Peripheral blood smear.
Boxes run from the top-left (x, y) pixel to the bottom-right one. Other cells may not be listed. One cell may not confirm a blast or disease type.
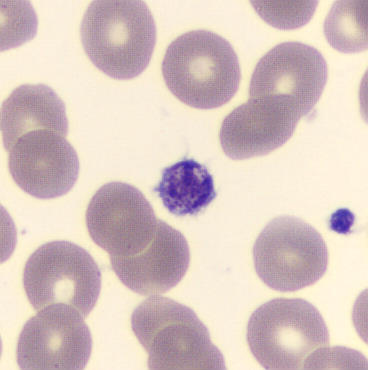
Giant platelet: (149, 159) to (229, 214)